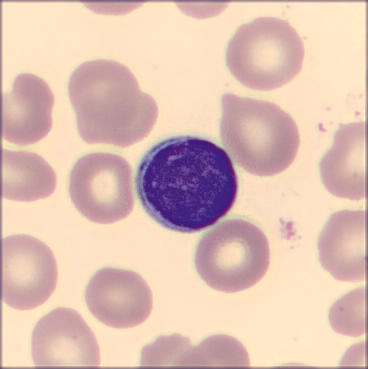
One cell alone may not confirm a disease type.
Stained blood film.
Cell type: chronic lymphocytic leukemia cell.